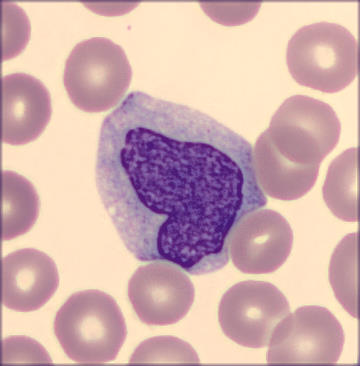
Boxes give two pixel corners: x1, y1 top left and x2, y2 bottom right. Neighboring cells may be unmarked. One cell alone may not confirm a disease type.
Microscope photo of a blood film.
Monocyte: x1=92 y1=88 x2=263 y2=279